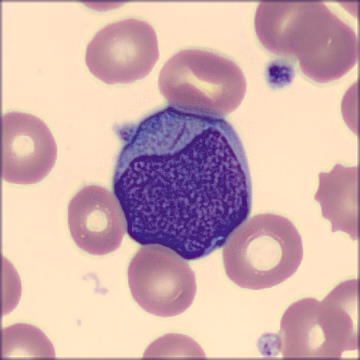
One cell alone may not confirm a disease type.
Stained blood film.
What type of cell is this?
Myeloblast.